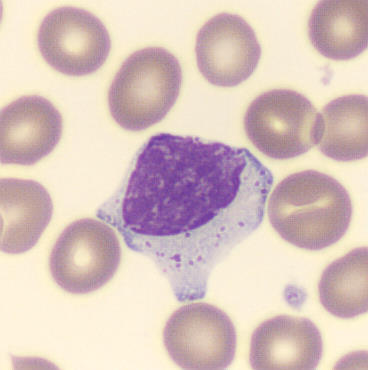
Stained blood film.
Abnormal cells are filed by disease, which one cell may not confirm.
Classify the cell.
This is a large granular lymphocyte.